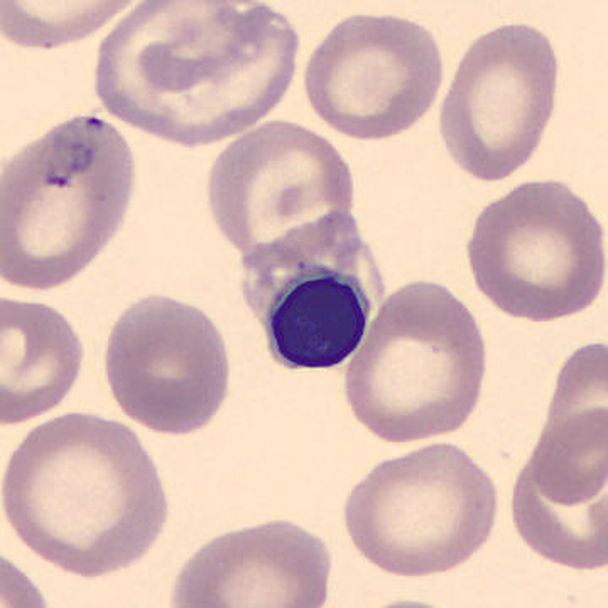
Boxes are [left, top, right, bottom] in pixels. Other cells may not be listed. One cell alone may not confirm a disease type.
Blood smear, cell morphology.
[242, 210, 381, 369]: erythroblast